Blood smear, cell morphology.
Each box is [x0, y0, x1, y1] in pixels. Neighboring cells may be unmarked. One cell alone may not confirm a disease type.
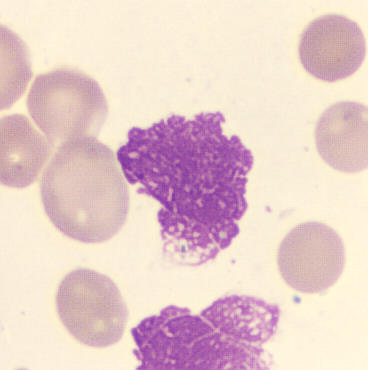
[116, 108, 257, 270]: lysed cell